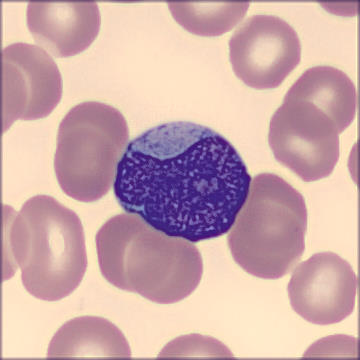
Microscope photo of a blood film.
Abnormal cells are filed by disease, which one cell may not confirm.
Myeloblast.